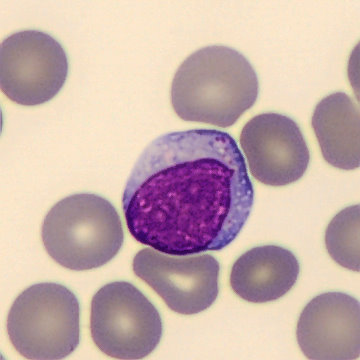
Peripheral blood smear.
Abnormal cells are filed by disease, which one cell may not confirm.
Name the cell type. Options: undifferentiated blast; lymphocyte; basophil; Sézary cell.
Lymphocyte.